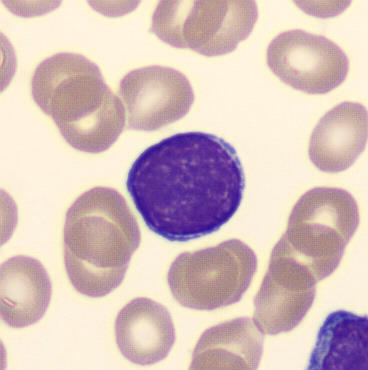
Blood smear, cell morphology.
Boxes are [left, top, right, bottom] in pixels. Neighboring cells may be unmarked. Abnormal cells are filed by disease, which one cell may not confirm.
[125, 126, 249, 243]: mantle cell lymphoma cell